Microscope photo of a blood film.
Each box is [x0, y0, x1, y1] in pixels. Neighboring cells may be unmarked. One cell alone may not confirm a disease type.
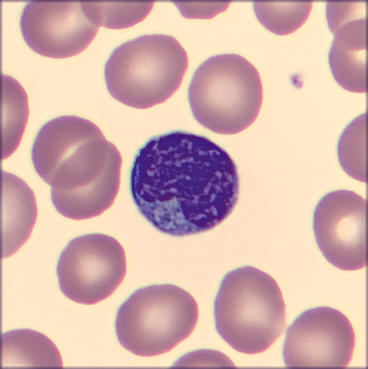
Lymphocyte: [127, 128, 241, 238]